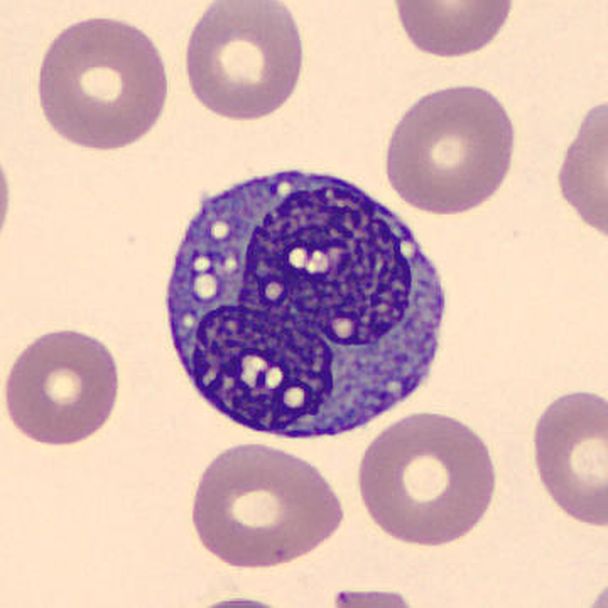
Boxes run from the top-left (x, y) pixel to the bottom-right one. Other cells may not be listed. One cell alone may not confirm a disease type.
Stained blood film.
Monoblast: (164, 163) to (448, 442)